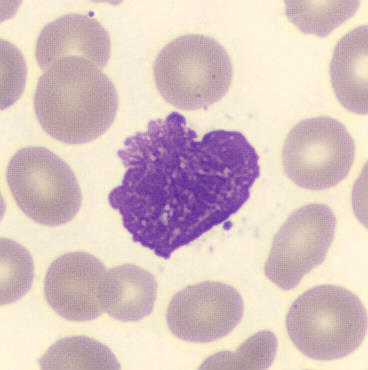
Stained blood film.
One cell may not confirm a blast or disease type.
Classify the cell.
The cell is a lysed cell.